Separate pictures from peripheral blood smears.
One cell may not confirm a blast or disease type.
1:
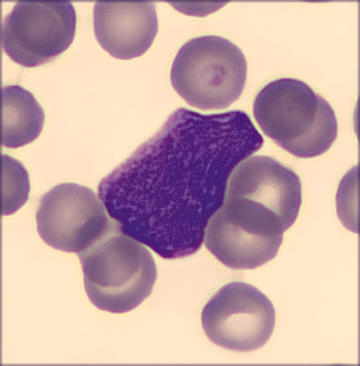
Myeloblast.
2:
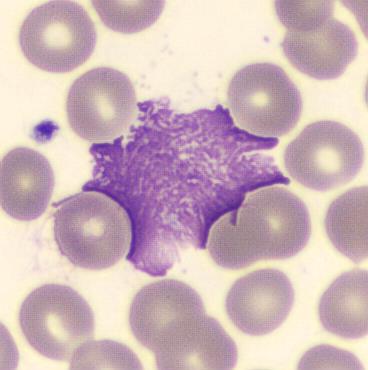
Lysed cell.
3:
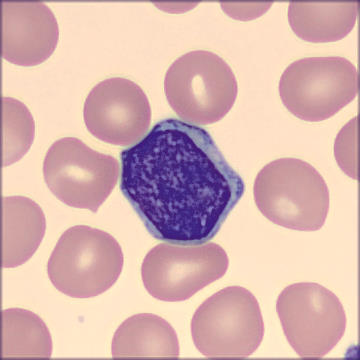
Chronic lymphocytic leukemia cell.
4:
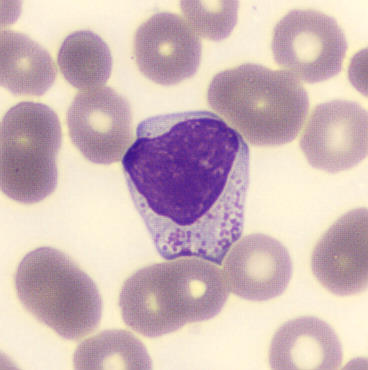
Large granular lymphocyte.